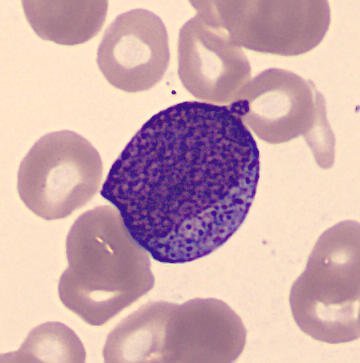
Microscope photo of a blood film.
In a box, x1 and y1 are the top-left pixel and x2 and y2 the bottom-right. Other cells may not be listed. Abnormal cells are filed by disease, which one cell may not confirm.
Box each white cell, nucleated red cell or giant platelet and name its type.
Promyelocyte: x1=101 y1=101 x2=262 y2=264